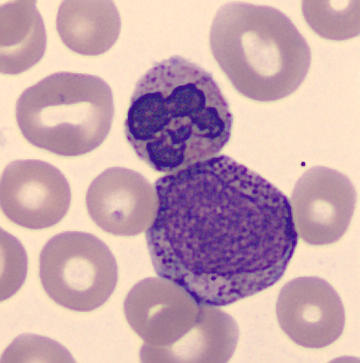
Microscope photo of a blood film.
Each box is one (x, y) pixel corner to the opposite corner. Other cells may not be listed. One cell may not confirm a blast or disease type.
Promyelocyte: (144, 154) to (298, 306)